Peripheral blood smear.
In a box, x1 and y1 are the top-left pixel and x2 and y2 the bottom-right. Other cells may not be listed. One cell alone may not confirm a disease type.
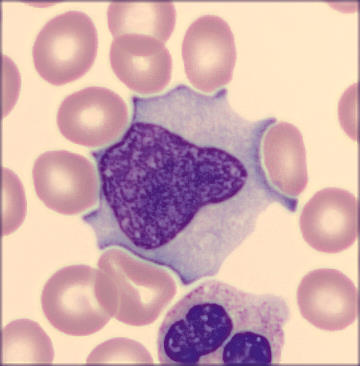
x1=90 y1=84 x2=269 y2=282: monocyte
x1=155 y1=279 x2=290 y2=366: neutrophil